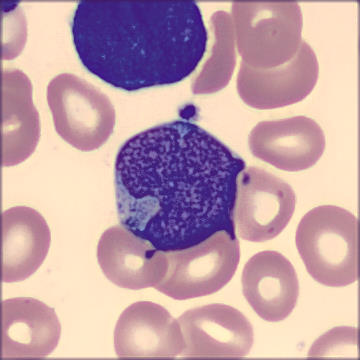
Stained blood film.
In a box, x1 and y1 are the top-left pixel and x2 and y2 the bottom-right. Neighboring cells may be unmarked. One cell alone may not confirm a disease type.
Myeloblast: x1=112 y1=119 x2=243 y2=251